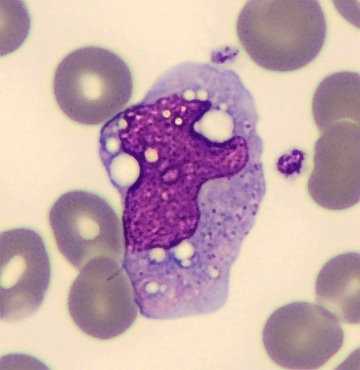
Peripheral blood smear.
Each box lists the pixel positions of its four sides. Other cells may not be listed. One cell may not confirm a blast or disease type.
Monocyte: left=100, top=57, right=265, bottom=323